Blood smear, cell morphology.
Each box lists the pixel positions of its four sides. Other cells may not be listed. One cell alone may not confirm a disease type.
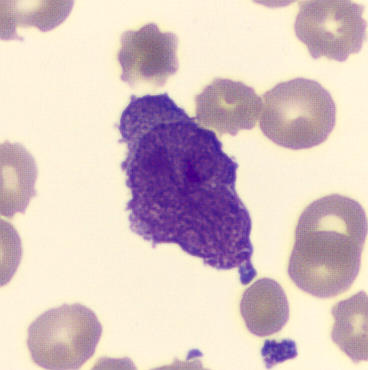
Acute promyelocytic leukemia (AML-M3) cell: left=115, top=91, right=254, bottom=274